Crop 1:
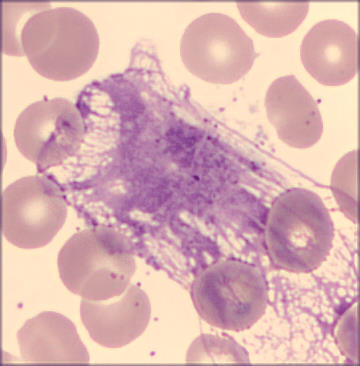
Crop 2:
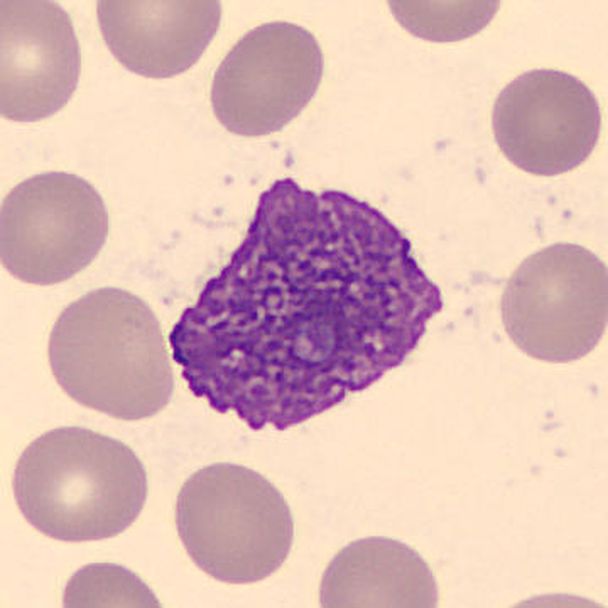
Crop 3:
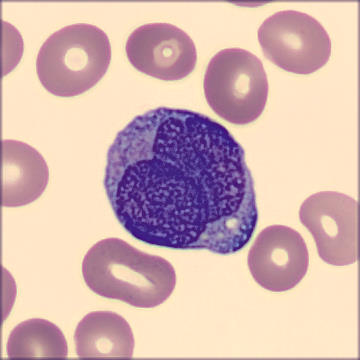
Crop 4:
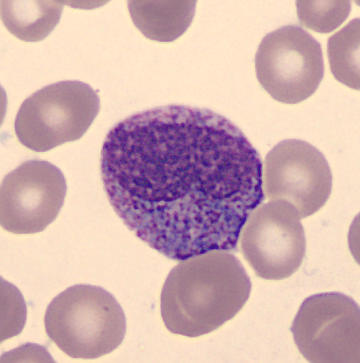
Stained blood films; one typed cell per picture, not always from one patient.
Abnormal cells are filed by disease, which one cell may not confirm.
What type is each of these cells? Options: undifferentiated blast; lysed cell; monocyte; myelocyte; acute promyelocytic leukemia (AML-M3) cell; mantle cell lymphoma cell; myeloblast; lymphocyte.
Crop 1: lysed cell
Crop 2: lysed cell
Crop 3: acute promyelocytic leukemia (AML-M3) cell
Crop 4: myelocyte